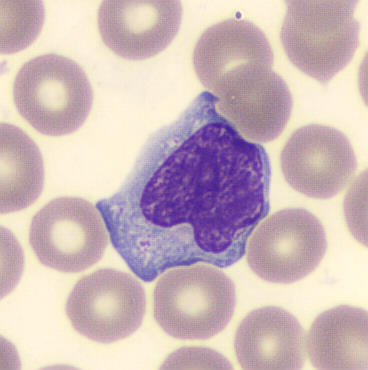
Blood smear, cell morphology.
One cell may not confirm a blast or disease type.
Cell type: hyperbasophilic/activated lymphocyte.